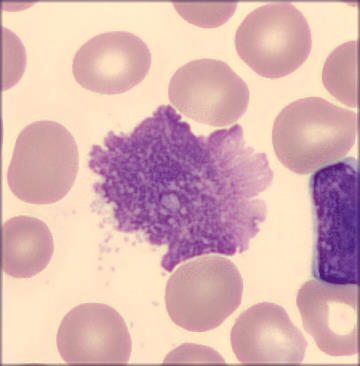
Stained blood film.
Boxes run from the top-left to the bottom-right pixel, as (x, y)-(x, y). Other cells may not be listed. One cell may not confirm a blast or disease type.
Lysed cell: (83, 103)-(270, 273)